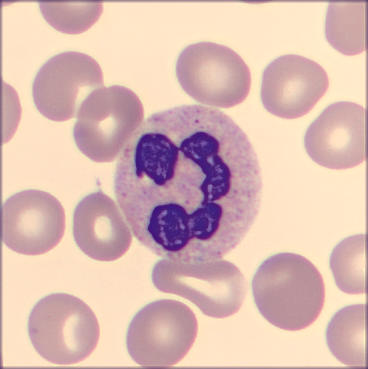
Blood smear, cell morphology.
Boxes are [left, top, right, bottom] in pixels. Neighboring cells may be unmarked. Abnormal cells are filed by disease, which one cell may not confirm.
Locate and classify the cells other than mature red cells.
Neutrophil: [113, 104, 263, 265]